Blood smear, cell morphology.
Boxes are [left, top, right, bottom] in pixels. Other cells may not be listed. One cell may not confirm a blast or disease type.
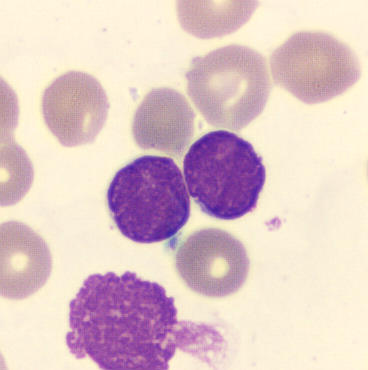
3 cells are marked: follicular lymphoma cell (2) and lysed cell (1).
Lysed cell: [50, 273, 186, 370]
Follicular lymphoma cell: [105, 153, 189, 243]
Follicular lymphoma cell: [181, 129, 269, 220]